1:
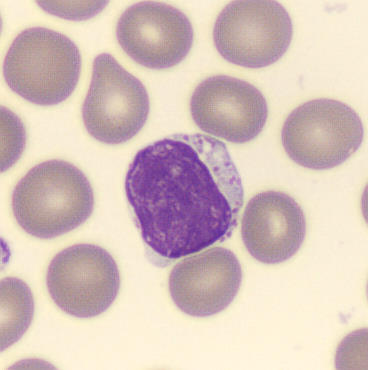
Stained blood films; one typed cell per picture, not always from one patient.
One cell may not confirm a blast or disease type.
Large granular lymphocyte.
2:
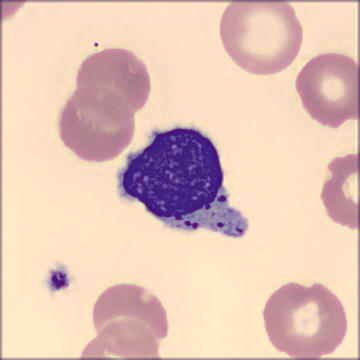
Large granular lymphocyte.
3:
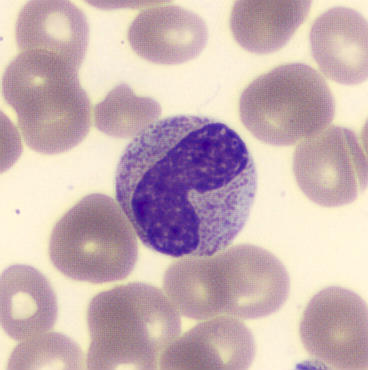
Metamyelocyte.